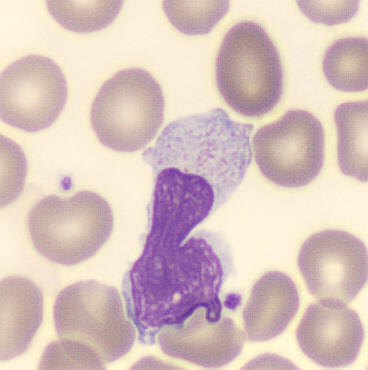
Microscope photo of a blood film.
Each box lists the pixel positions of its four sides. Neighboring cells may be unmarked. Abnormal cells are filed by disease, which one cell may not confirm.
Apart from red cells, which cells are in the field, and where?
Large granular lymphocyte: left=121, top=229, right=231, bottom=344
Large granular lymphocyte: left=135, top=100, right=256, bottom=325